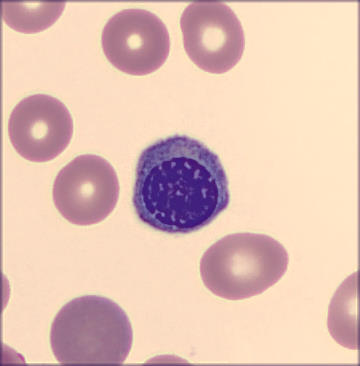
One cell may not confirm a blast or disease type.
Blood smear, cell morphology.
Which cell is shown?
The cell is an erythroblast.